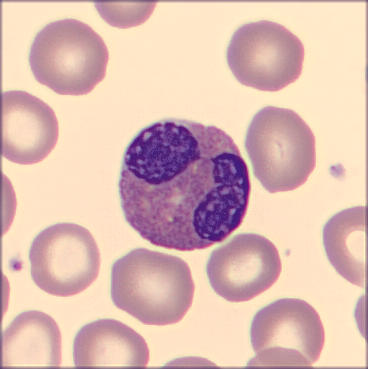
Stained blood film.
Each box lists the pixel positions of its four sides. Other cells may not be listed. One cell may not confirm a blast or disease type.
Eosinophil: left=115, top=117, right=251, bottom=253